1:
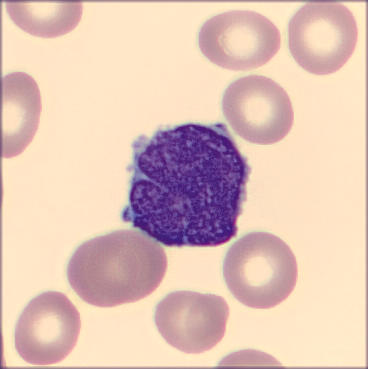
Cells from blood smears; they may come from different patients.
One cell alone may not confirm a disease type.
Lymphoblast.
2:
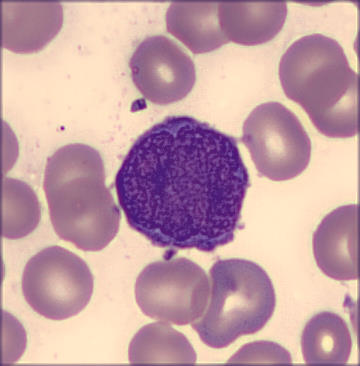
Acute promyelocytic leukemia (AML-M3) cell.
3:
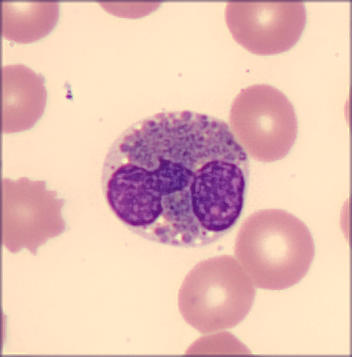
Eosinophil.
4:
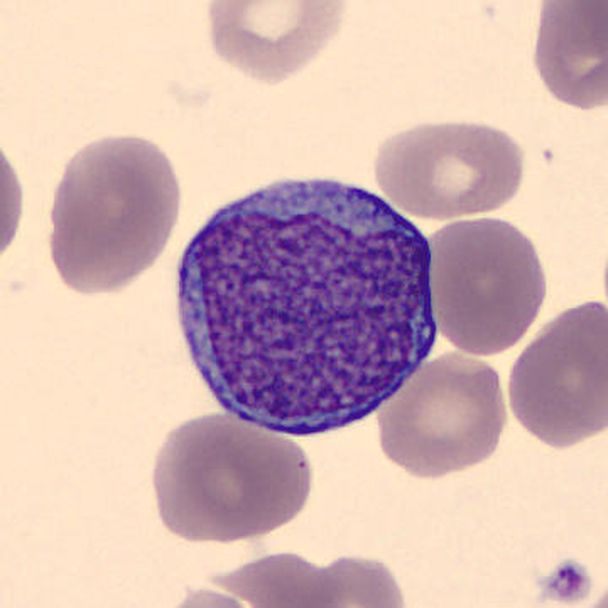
Myeloblast.